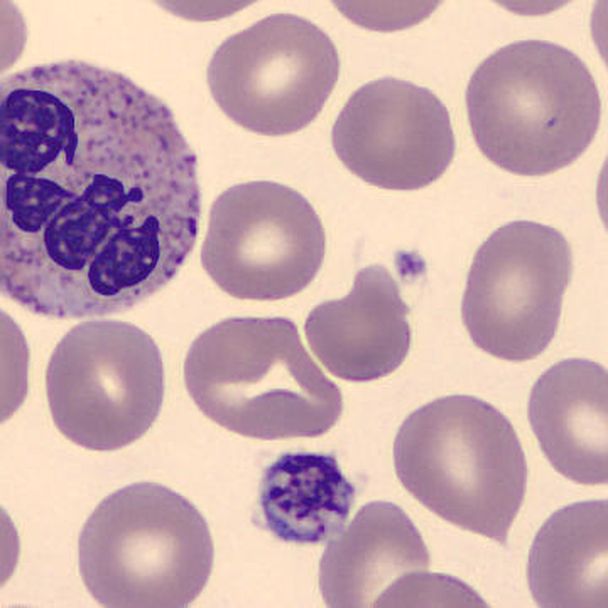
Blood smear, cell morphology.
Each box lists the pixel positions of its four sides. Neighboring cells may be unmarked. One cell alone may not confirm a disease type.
left=1, top=54, right=205, bottom=322: neutrophil